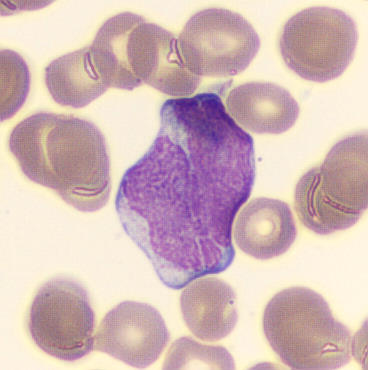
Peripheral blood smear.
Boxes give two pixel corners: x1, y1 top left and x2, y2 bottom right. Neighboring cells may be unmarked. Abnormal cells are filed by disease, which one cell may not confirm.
Acute promyelocytic leukemia (AML-M3) cell: x1=113 y1=86 x2=258 y2=293